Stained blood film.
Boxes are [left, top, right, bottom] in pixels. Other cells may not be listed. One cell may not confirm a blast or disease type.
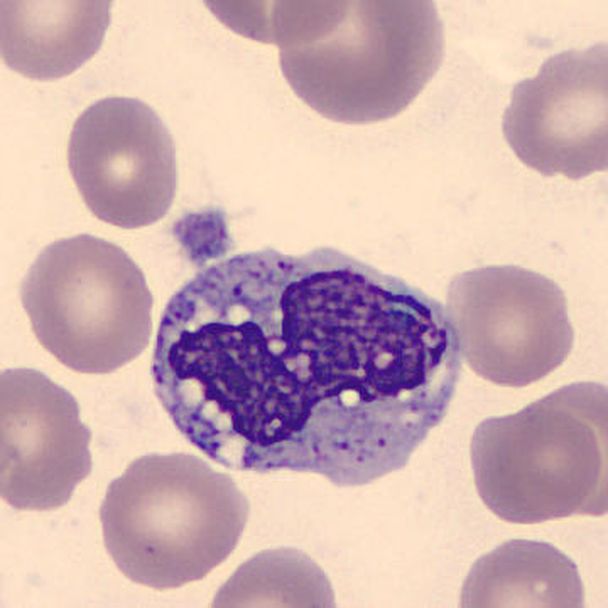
Monocyte: [150, 238, 465, 488]